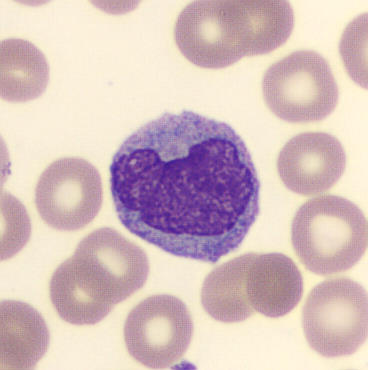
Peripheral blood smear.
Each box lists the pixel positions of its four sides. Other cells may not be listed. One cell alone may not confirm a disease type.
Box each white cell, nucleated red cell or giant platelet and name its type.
Monocyte: left=107, top=108, right=263, bottom=264